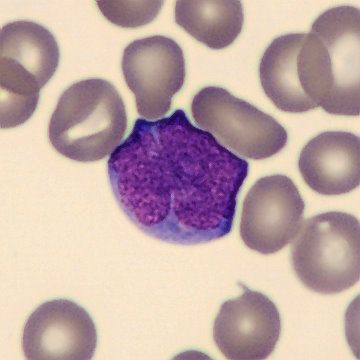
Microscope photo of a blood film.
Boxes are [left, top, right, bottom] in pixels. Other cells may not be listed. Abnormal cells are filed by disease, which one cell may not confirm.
Undifferentiated blast: [104, 105, 248, 249]
Undifferentiated blast: [151, 348, 235, 359]